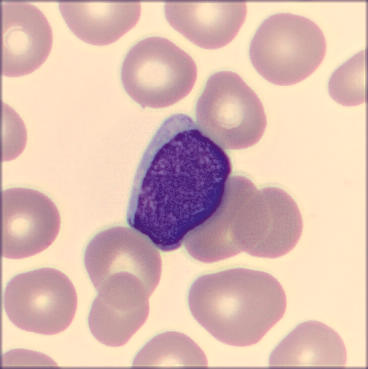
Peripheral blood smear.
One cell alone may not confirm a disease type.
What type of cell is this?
Chronic lymphocytic leukemia cell.